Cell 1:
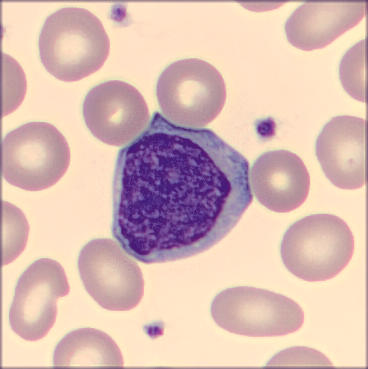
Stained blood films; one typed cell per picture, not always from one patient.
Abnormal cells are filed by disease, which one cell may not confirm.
Chronic lymphocytic leukemia cell.
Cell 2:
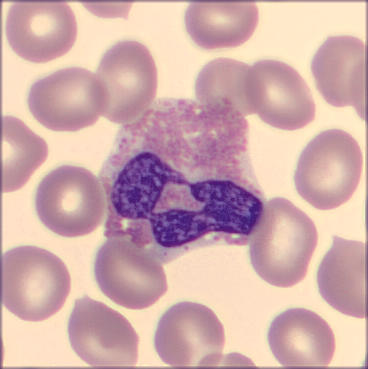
Eosinophil.